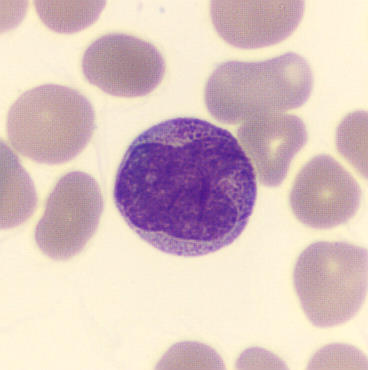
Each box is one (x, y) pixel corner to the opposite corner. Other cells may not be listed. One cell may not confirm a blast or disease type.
Stained blood film.
(111, 116) to (259, 261): acute promyelocytic leukemia (AML-M3) cell